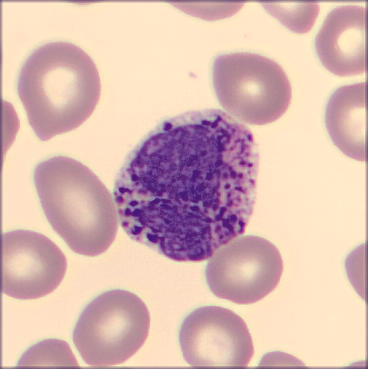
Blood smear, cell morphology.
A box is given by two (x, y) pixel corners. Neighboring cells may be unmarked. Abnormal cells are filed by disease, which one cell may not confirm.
(112, 108)-(260, 263): basophil